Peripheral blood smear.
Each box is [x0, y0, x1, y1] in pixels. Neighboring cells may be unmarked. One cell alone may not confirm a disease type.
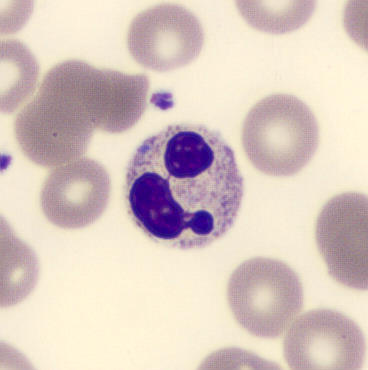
Neutrophil: [124, 121, 245, 251]